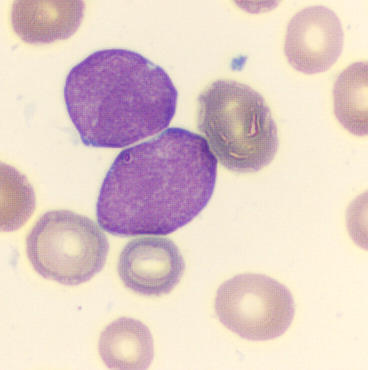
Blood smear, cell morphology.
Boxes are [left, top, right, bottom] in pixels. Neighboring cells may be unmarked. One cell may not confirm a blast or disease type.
[61, 45, 180, 150]: lymphoblast
[96, 126, 219, 238]: lymphoblast